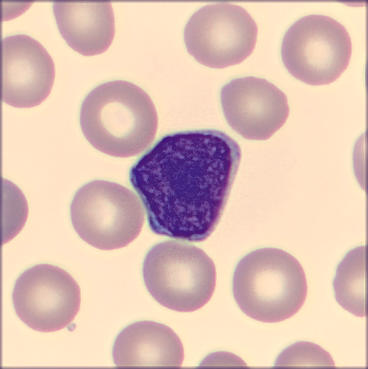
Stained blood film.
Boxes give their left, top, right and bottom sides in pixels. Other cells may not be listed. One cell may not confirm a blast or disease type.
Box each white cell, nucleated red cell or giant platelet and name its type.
Chronic lymphocytic leukemia cell: left=129, top=126, right=241, bottom=241